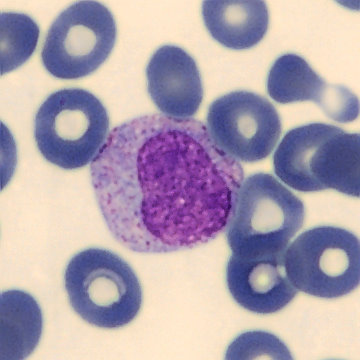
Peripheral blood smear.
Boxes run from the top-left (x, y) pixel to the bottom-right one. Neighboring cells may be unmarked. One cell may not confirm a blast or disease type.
(88, 113) to (243, 255): myelocyte